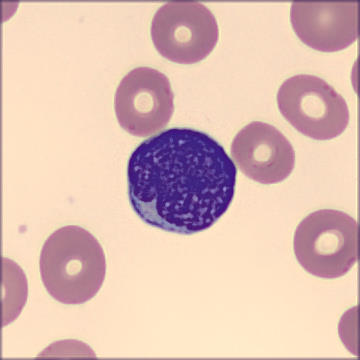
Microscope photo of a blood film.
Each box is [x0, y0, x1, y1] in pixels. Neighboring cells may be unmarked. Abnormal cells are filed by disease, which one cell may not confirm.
Lymphoblast: [125, 125, 237, 236]